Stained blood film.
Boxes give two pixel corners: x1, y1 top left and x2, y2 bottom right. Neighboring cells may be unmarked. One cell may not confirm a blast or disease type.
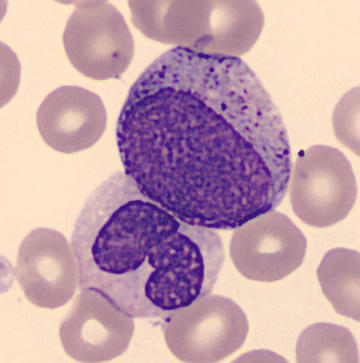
x1=113 y1=45 x2=290 y2=233: myelocyte